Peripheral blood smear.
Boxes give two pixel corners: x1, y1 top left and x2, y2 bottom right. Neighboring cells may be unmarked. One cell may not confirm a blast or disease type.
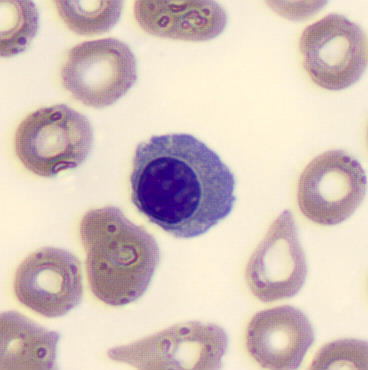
Erythroblast: x1=128 y1=128 x2=241 y2=240